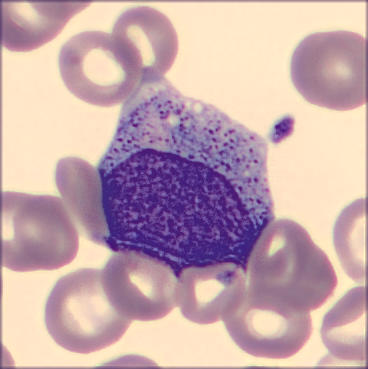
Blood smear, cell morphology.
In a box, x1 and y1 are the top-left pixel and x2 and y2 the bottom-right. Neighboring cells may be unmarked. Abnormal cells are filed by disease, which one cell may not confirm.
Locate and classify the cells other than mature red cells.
Promyelocyte: x1=88 y1=76 x2=272 y2=297